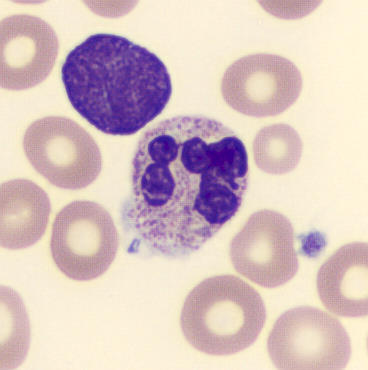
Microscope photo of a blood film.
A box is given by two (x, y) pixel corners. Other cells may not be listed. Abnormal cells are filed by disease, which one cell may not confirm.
Mantle cell lymphoma cell: (54, 19)-(175, 127)
Neutrophil: (122, 114)-(252, 261)